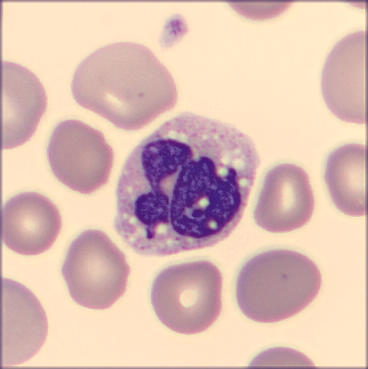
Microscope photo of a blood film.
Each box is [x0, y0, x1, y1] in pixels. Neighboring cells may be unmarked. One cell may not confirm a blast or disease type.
Neutrophil: [113, 111, 258, 260]